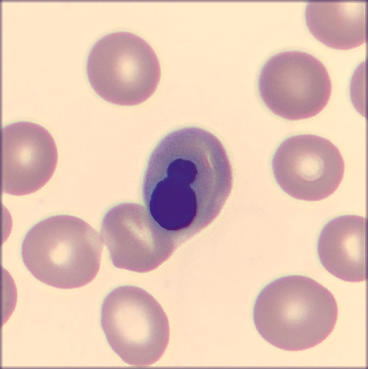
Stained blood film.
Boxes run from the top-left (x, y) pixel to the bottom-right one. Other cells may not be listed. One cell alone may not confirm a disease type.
Erythroblast: (139, 125) to (232, 252)